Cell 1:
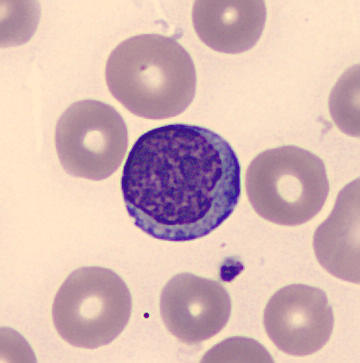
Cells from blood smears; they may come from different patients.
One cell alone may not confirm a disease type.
Chronic lymphocytic leukemia cell.
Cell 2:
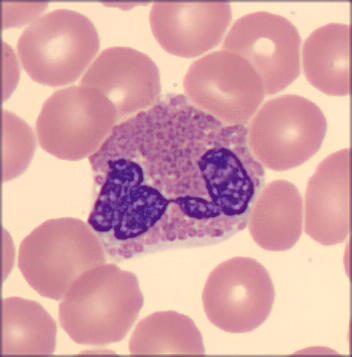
Eosinophil.
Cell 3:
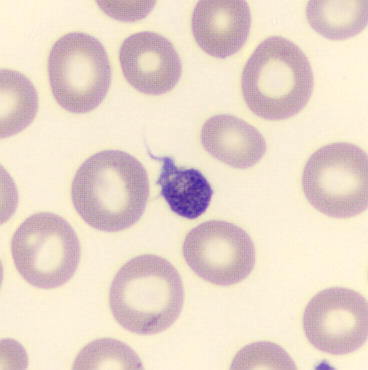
Giant platelet.